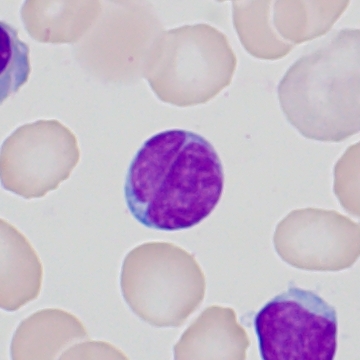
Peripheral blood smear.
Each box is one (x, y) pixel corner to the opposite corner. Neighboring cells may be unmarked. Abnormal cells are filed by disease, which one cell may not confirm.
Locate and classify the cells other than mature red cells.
Follicular lymphoma cell: (120, 124) to (228, 236)
Follicular lymphoma cell: (252, 289) to (340, 360)